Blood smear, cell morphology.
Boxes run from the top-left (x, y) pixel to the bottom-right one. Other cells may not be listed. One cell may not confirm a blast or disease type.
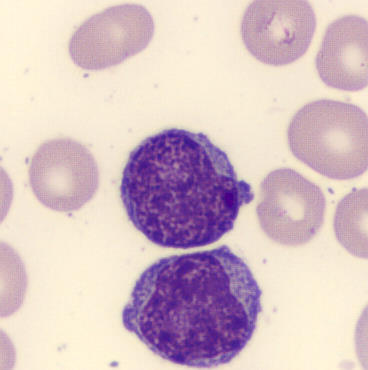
(117, 124) to (251, 253): lymphoblast
(119, 244) to (264, 369): lymphoblast